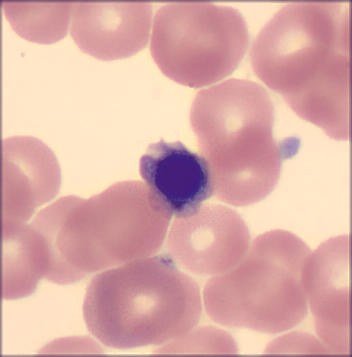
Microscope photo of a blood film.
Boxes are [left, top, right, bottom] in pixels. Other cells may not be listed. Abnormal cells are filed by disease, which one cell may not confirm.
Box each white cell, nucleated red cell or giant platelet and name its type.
Erythroblast: [139, 139, 212, 215]